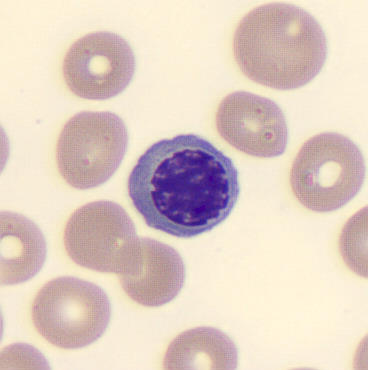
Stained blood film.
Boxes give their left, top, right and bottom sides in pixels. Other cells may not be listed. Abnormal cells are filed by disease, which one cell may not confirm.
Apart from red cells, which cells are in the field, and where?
Erythroblast: left=128, top=131, right=241, bottom=239